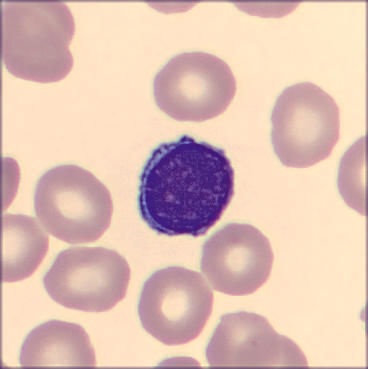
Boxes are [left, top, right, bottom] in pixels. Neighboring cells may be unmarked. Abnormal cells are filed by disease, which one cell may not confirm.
Blood smear, cell morphology.
Chronic lymphocytic leukemia cell: [135, 133, 235, 239]